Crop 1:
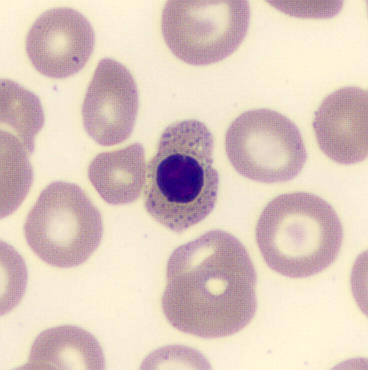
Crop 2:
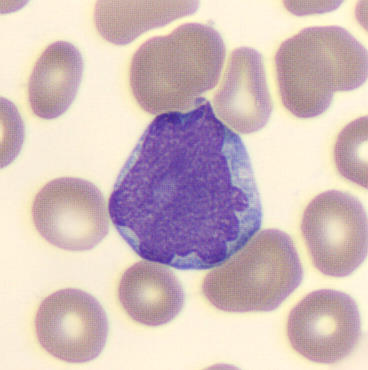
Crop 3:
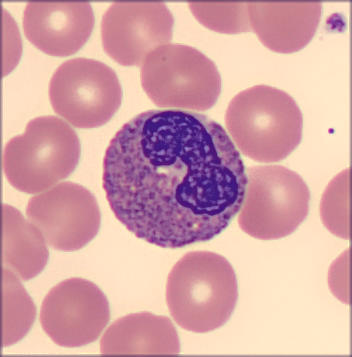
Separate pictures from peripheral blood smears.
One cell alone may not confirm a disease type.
Crop 1: erythroblast
Crop 2: undifferentiated blast
Crop 3: eosinophil